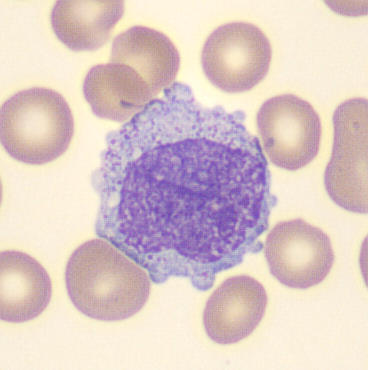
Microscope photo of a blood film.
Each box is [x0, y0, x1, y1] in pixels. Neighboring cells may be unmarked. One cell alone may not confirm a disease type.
[93, 82, 275, 293]: monocyte